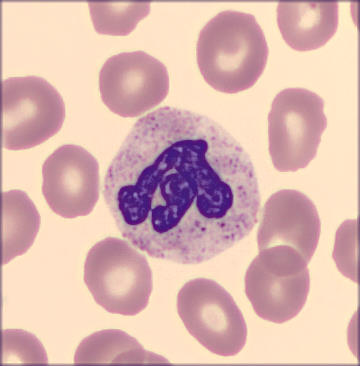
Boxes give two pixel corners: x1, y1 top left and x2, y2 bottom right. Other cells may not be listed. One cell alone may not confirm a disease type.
Microscope photo of a blood film.
x1=103 y1=106 x2=260 y2=266: neutrophil